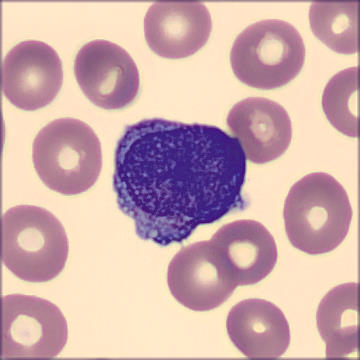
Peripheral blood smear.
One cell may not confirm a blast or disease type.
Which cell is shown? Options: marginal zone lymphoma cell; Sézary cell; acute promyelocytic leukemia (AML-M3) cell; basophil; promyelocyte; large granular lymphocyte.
Acute promyelocytic leukemia (AML-M3) cell.